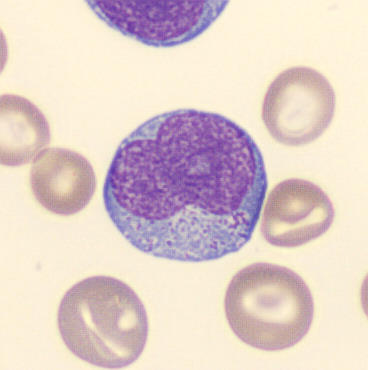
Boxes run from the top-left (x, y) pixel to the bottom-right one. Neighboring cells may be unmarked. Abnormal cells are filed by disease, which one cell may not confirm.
Microscope photo of a blood film.
Hyperbasophilic/activated lymphocyte: (97, 104) to (273, 268)